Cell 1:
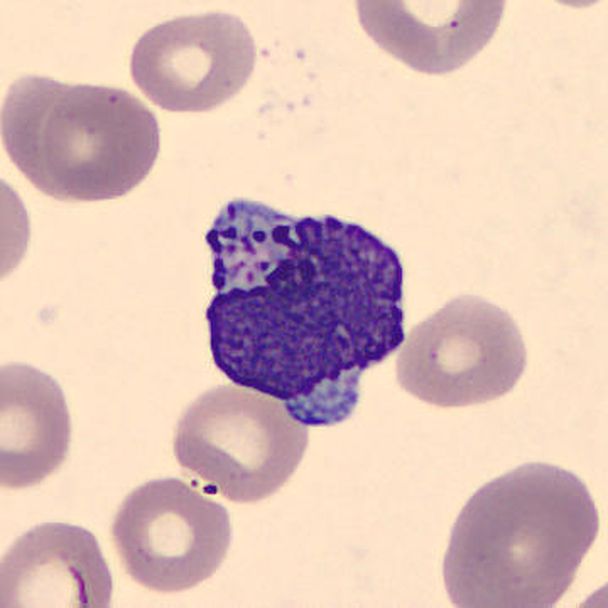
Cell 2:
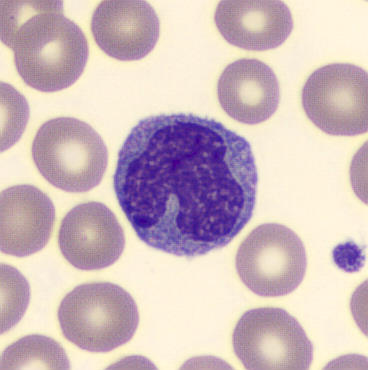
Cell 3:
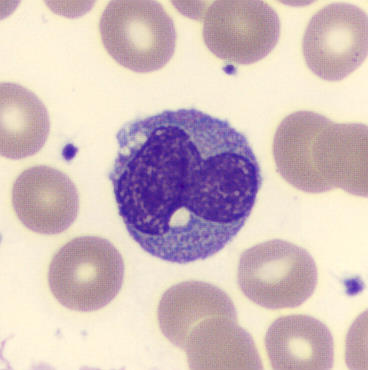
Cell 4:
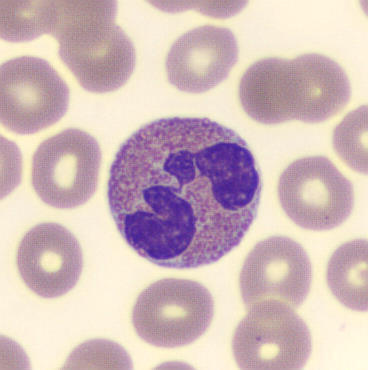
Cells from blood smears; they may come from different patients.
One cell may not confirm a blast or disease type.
Cell 1: large granular lymphocyte
Cell 2: monocyte
Cell 3: monocyte
Cell 4: eosinophil